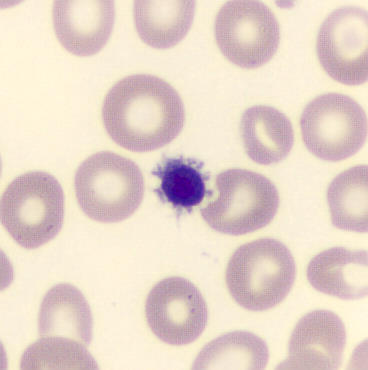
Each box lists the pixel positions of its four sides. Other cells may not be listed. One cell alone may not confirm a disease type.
Blood smear, cell morphology.
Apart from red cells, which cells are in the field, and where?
Giant platelet: left=151, top=154, right=209, bottom=215